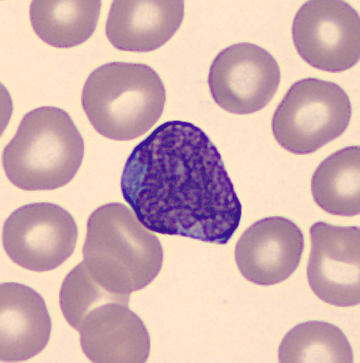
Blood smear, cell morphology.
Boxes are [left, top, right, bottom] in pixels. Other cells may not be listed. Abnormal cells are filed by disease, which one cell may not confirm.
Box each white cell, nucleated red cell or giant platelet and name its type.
Lymphoblast: [118, 118, 243, 245]